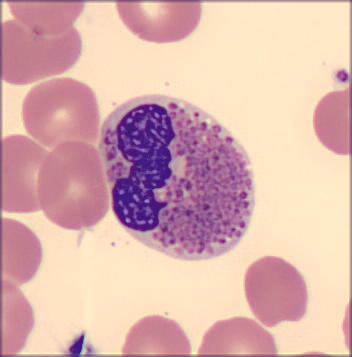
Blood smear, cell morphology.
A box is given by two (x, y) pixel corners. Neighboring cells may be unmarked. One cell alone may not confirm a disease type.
Lysed cell: (52, 328)-(102, 356)
Eosinophil: (98, 95)-(258, 262)